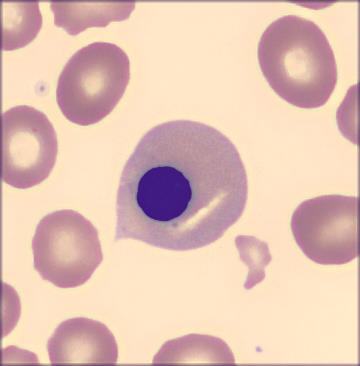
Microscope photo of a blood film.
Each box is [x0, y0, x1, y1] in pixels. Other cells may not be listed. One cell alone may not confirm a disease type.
Erythroblast: [113, 119, 249, 253]